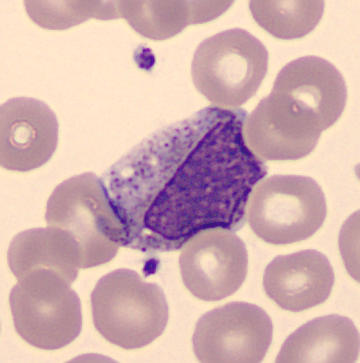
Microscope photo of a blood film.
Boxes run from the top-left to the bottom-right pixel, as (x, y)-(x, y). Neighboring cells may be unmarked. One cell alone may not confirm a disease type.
Myelocyte: (103, 103)-(266, 253)